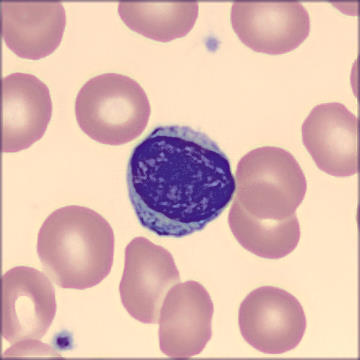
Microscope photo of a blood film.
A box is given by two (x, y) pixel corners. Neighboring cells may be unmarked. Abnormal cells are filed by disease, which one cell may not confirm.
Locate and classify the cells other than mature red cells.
Chronic lymphocytic leukemia cell: (125, 122)-(235, 238)